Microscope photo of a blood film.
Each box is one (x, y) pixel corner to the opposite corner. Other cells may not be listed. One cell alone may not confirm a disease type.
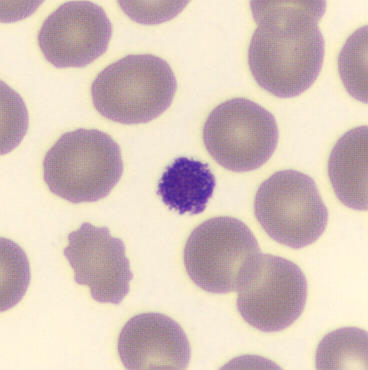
(154, 154) to (216, 218): giant platelet